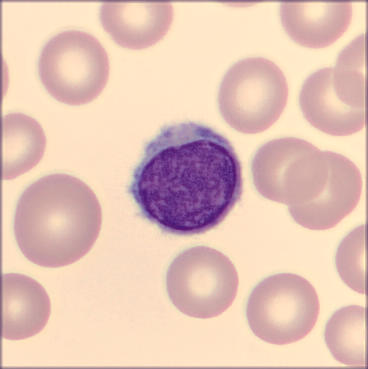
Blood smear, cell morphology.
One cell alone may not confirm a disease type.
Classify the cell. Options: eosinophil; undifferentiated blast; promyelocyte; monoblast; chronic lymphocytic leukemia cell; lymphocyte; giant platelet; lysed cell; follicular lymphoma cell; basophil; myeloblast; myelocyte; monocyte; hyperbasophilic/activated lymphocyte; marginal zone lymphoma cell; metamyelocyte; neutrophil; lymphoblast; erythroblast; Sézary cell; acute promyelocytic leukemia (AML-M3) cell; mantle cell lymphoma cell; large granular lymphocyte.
The cell is a marginal zone lymphoma cell.